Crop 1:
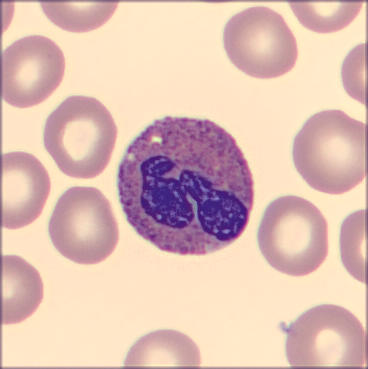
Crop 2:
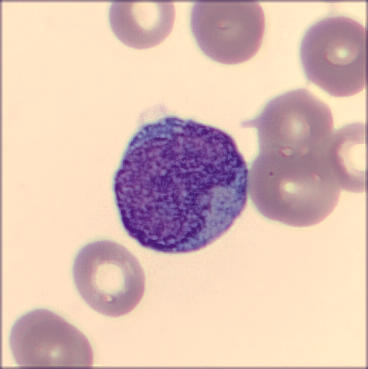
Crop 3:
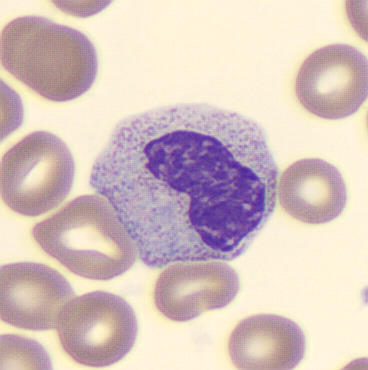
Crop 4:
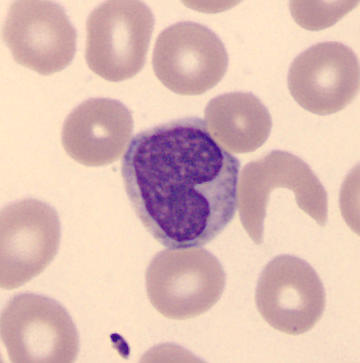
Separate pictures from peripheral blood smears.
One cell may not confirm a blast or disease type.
Crop 1: eosinophil
Crop 2: myeloblast
Crop 3: metamyelocyte
Crop 4: metamyelocyte